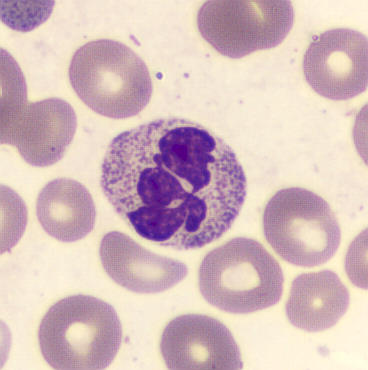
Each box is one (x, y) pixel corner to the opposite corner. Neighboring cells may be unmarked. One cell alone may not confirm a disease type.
Peripheral blood smear.
(99, 113) to (248, 252): neutrophil